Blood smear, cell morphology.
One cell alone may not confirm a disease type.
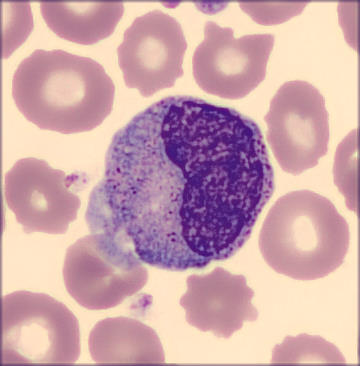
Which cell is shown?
The cell is a metamyelocyte.